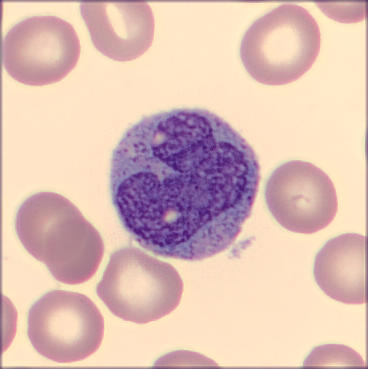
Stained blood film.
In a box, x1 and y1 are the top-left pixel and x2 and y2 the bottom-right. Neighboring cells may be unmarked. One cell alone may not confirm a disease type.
Monocyte: x1=106 y1=104 x2=260 y2=261